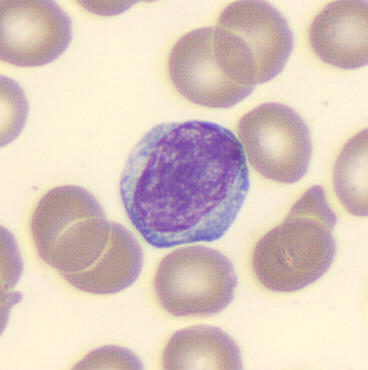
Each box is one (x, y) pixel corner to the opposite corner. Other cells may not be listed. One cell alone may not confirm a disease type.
Blood smear, cell morphology.
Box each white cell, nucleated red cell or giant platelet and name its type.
Chronic lymphocytic leukemia cell: (117, 114) to (252, 251)